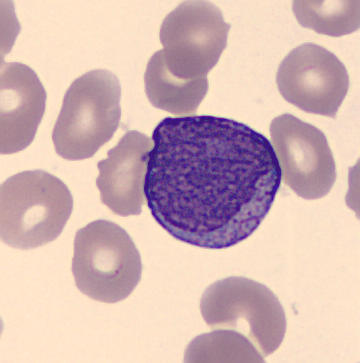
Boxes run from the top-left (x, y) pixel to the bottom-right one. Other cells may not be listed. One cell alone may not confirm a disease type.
Stained blood film.
Acute promyelocytic leukemia (AML-M3) cell: (140, 112) to (281, 253)